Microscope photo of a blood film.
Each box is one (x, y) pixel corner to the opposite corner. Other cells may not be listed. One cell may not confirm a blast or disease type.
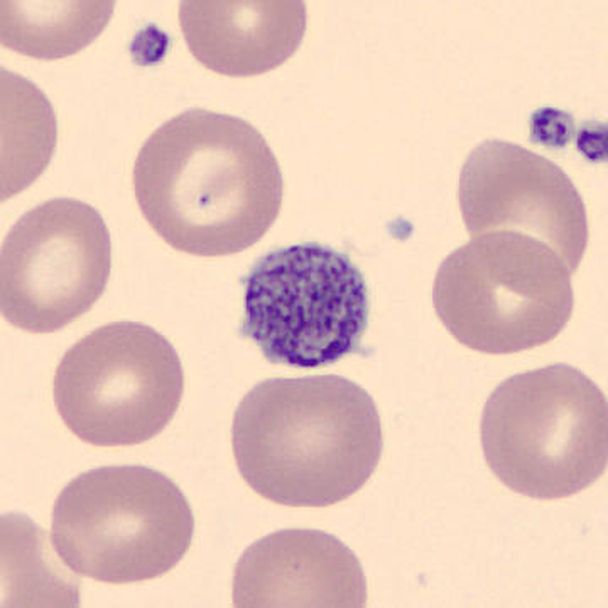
Giant platelet: (226, 216) to (370, 376)